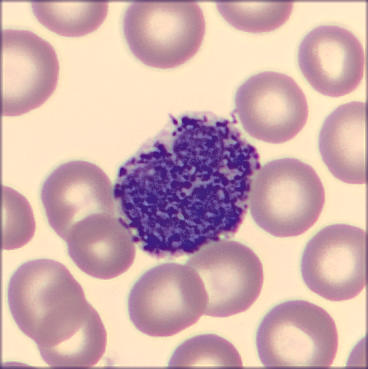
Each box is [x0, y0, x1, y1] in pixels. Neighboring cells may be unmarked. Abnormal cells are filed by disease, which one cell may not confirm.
Blood smear, cell morphology.
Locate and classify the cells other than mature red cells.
Basophil: [112, 109, 261, 260]